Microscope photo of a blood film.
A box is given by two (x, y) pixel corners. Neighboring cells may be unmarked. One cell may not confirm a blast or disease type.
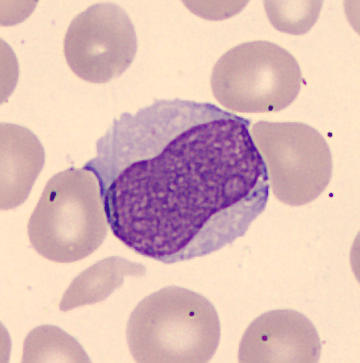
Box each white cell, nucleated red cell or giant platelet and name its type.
Monocyte: (89, 97)-(273, 266)